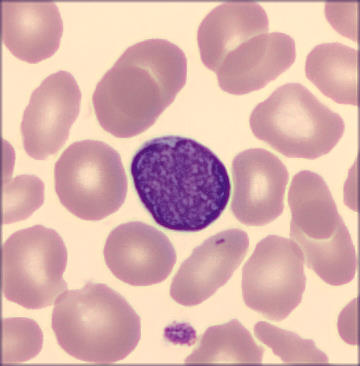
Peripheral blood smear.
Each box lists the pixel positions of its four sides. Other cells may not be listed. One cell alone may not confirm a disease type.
left=129, top=133, right=230, bottom=232: lymphoblast